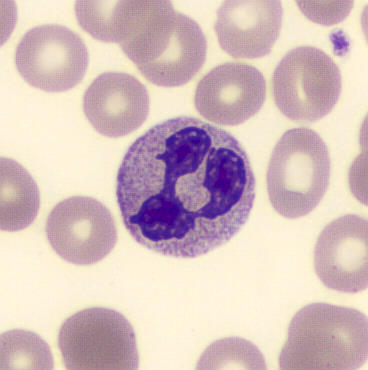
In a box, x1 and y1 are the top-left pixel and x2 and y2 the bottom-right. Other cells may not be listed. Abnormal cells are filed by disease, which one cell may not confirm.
Blood smear, cell morphology.
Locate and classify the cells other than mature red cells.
Neutrophil: x1=114 y1=114 x2=259 y2=262